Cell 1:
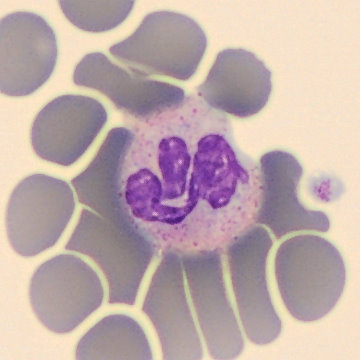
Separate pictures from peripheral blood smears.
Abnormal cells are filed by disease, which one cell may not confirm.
Neutrophil.
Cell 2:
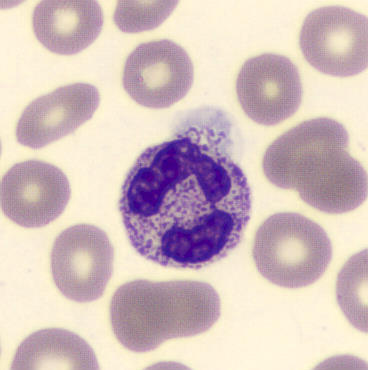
Neutrophil.
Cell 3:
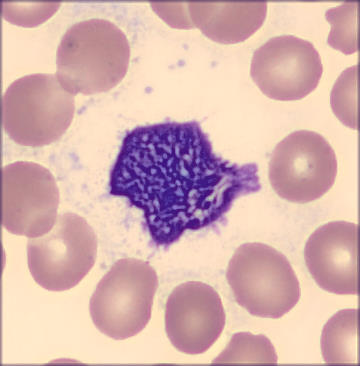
Lysed cell.